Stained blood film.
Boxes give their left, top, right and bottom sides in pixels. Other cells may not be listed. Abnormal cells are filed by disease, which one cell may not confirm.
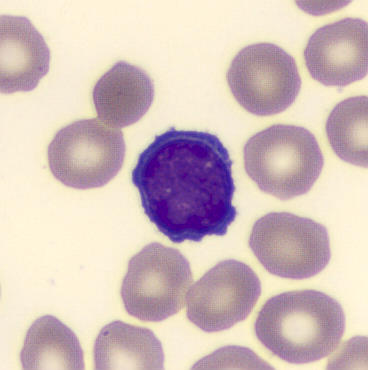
Lymphocyte: left=131, top=125, right=238, bottom=243